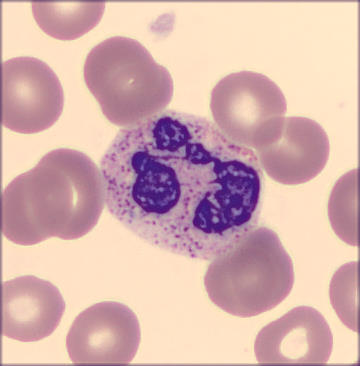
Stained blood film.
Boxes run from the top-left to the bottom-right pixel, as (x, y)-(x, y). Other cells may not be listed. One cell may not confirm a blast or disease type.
Neutrophil: (98, 109)-(263, 262)